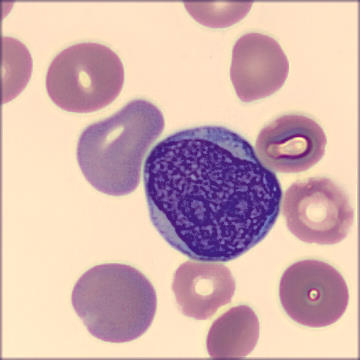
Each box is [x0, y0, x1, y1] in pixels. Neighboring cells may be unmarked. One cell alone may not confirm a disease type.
Stained blood film.
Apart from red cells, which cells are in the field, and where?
Lymphoblast: [140, 122, 281, 263]